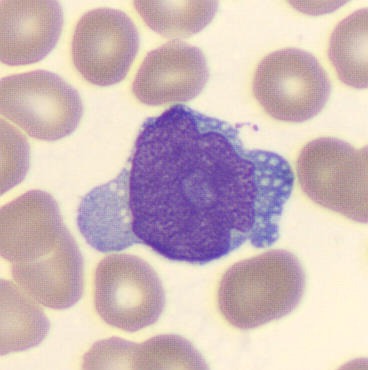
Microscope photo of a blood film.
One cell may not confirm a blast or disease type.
The cell is an undifferentiated blast.